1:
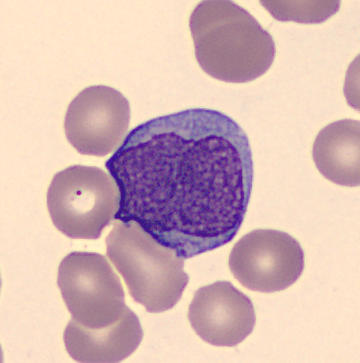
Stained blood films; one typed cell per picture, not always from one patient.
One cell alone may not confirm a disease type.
Myeloblast.
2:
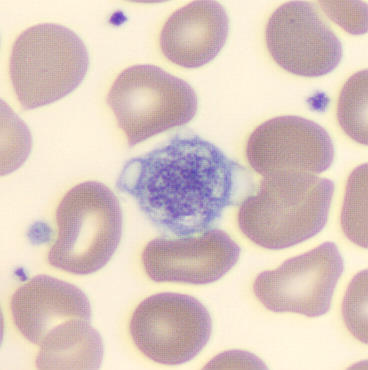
Giant platelet.
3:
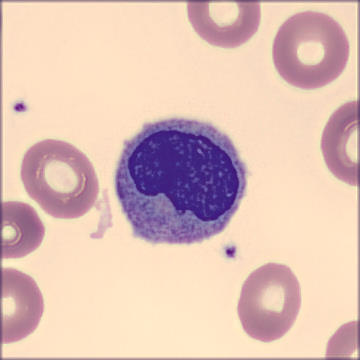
Monocyte.
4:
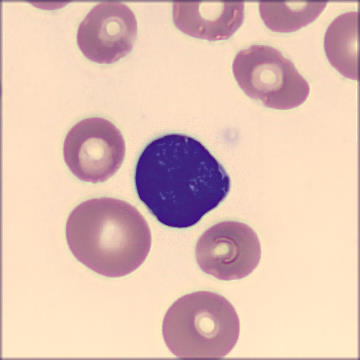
Lymphoblast.
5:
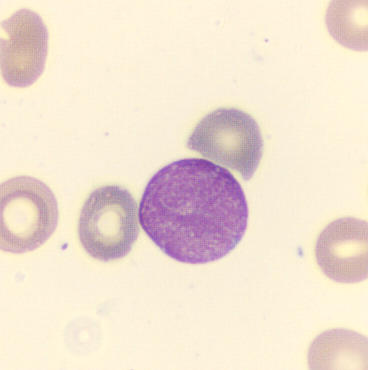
Lymphoblast.
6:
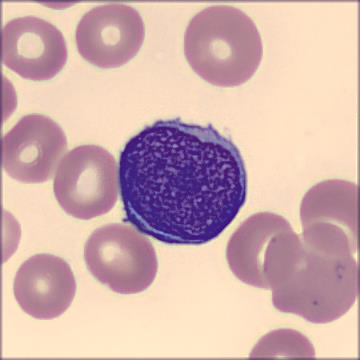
Undifferentiated blast.